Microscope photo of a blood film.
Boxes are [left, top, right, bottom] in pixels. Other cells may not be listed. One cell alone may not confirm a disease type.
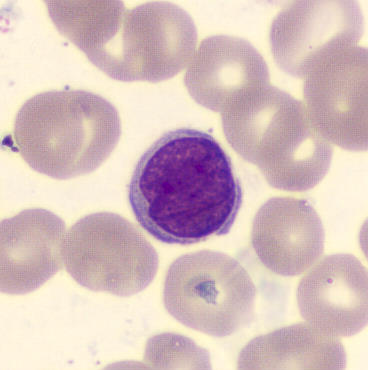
[127, 126, 243, 247]: Sézary cell